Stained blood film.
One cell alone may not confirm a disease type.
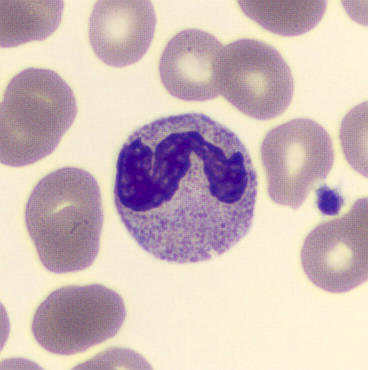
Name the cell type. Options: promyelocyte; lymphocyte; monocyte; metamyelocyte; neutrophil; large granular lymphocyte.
This is a neutrophil.